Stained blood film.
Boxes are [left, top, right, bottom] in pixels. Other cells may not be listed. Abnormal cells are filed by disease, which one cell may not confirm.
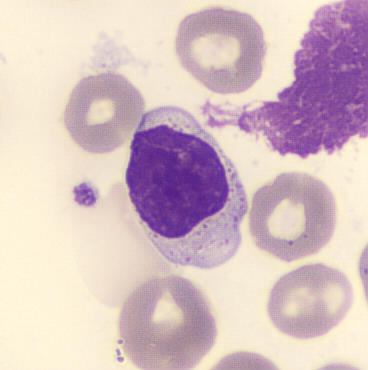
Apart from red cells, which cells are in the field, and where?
Large granular lymphocyte: [112, 106, 237, 269]